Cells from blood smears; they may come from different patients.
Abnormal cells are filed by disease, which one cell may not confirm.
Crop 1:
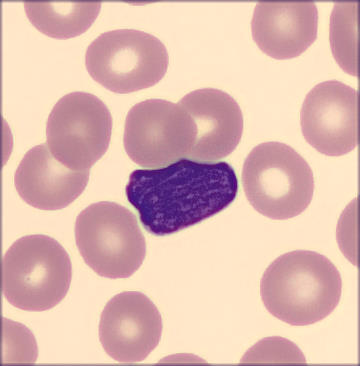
Follicular lymphoma cell.
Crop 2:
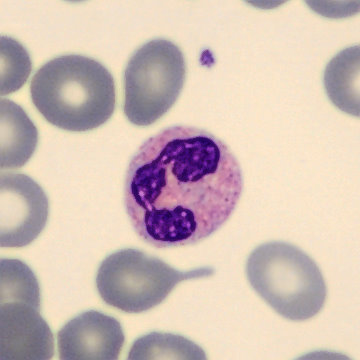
Neutrophil.
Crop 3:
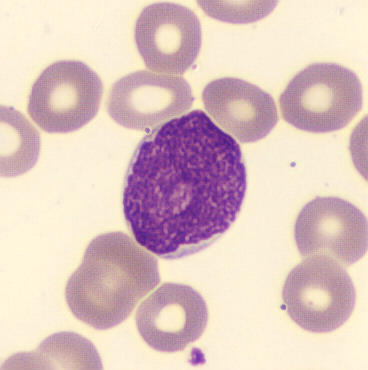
Myeloblast or undifferentiated blast (labeled differently on repeated readings).